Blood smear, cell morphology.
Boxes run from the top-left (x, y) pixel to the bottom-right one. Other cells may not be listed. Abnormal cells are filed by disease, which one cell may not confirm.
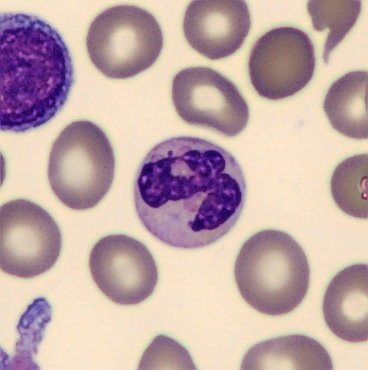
Neutrophil: (131, 133) to (249, 250)